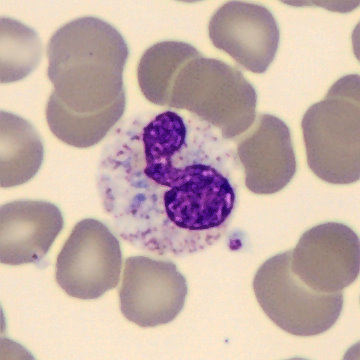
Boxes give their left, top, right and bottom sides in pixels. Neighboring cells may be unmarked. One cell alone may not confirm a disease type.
Microscope photo of a blood film.
Neutrophil: left=95, top=109, right=239, bottom=260